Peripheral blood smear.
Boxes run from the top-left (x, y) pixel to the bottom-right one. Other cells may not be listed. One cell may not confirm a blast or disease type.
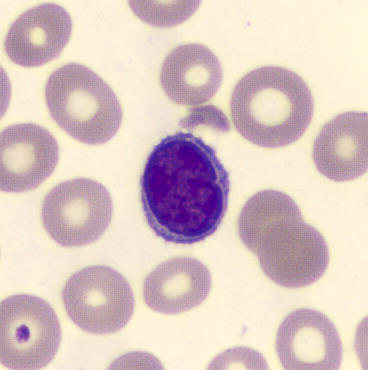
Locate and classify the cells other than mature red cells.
Lymphocyte: (137, 129) to (232, 245)